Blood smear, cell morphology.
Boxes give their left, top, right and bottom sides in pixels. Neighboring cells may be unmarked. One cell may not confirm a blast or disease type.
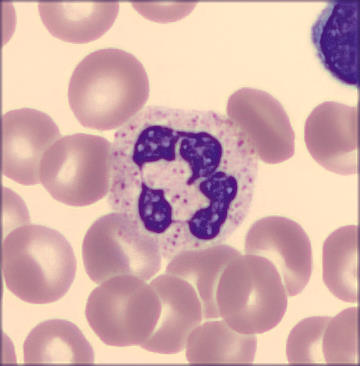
Neutrophil: left=108, top=102, right=256, bottom=261